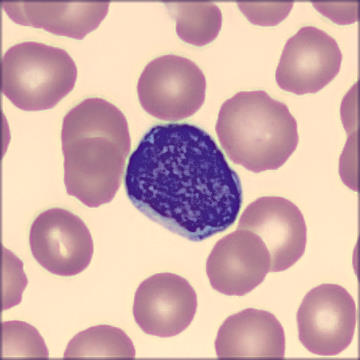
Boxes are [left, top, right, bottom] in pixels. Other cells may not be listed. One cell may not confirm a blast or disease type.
Stained blood film.
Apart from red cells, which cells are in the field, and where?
Chronic lymphocytic leukemia cell: [124, 120, 242, 243]